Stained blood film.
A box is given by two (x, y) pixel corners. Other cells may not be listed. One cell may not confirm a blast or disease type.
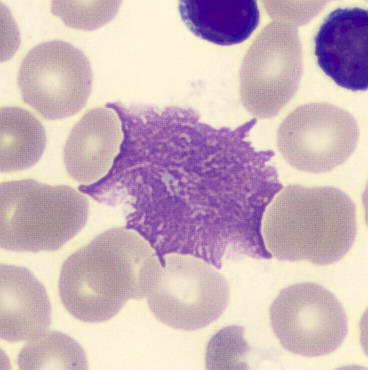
(83, 101)-(282, 274): lysed cell